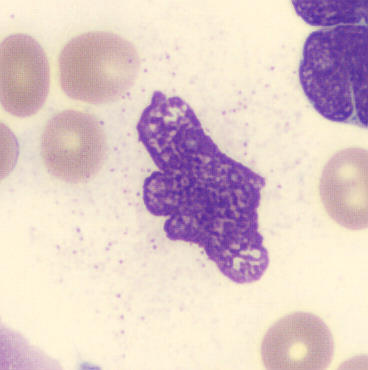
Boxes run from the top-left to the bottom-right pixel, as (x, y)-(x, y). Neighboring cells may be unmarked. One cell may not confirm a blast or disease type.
Blood smear, cell morphology.
Lysed cell: (135, 88)-(270, 288)